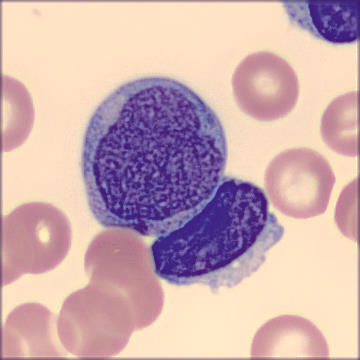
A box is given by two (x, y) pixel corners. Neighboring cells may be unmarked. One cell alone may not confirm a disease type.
Microscope photo of a blood film.
(79, 74)-(228, 236): monoblast
(140, 180)-(228, 270): monoblast